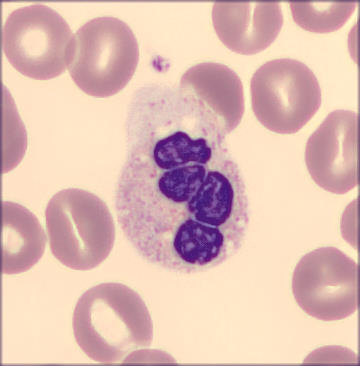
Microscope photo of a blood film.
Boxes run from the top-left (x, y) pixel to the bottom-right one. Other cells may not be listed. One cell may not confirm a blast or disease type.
Neutrophil: (113, 80) to (249, 277)